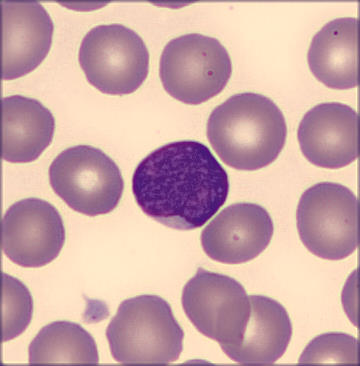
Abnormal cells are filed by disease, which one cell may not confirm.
Blood smear, cell morphology.
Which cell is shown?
Follicular lymphoma cell.